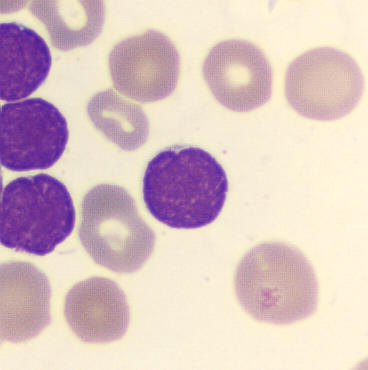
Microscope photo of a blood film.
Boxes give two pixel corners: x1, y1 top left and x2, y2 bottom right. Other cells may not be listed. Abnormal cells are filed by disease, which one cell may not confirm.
Follicular lymphoma cell: x1=139 y1=142 x2=231 y2=230